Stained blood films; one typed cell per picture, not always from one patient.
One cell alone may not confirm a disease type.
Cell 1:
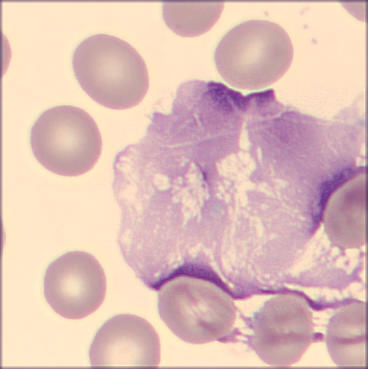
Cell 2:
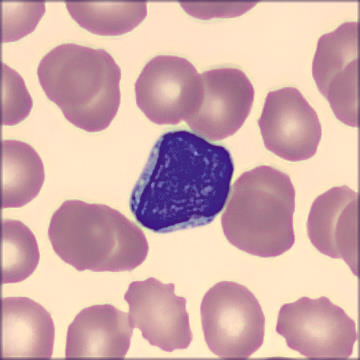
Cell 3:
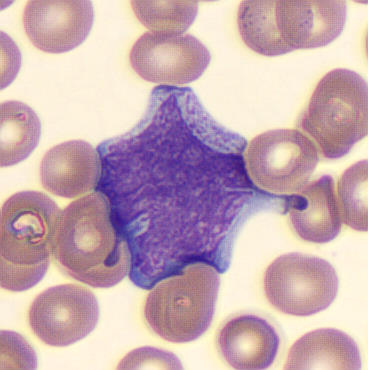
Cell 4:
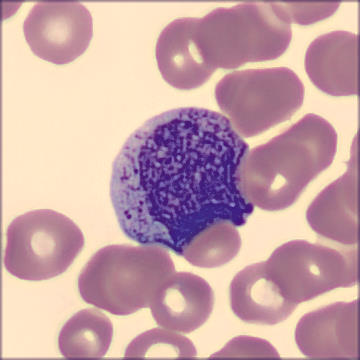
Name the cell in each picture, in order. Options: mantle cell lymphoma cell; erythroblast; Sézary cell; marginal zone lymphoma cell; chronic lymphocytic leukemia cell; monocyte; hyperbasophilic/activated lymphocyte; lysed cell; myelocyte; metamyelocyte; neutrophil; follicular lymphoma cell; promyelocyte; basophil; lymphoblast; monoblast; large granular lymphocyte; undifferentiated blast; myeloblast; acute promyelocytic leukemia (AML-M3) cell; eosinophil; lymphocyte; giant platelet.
Cell 1: lysed cell
Cell 2: chronic lymphocytic leukemia cell
Cell 3: myeloblast
Cell 4: acute promyelocytic leukemia (AML-M3) cell